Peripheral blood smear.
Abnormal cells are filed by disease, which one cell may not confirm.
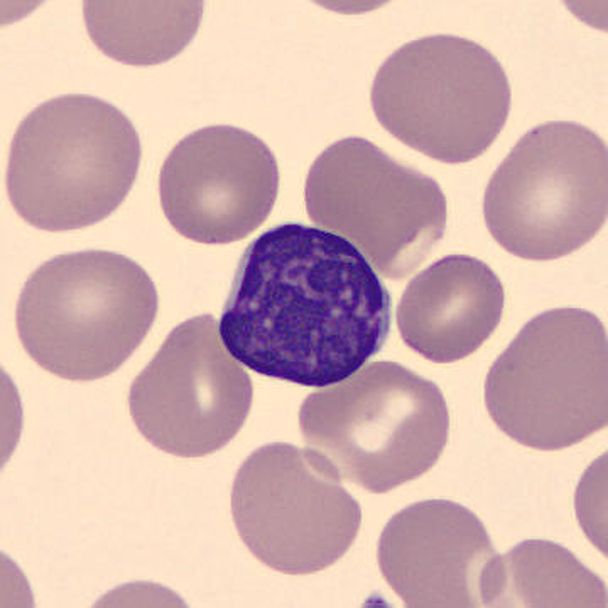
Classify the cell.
Chronic lymphocytic leukemia cell.